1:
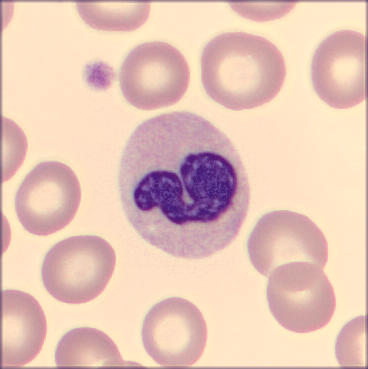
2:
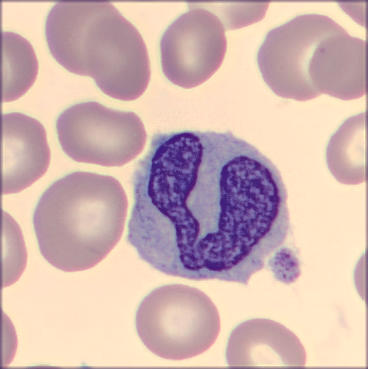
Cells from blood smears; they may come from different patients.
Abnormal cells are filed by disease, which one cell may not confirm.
1: neutrophil
2: monocyte